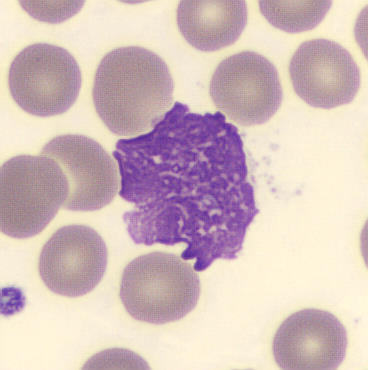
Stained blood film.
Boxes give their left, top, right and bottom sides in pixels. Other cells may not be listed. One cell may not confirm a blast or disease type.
Lysed cell: left=112, top=101, right=260, bottom=271